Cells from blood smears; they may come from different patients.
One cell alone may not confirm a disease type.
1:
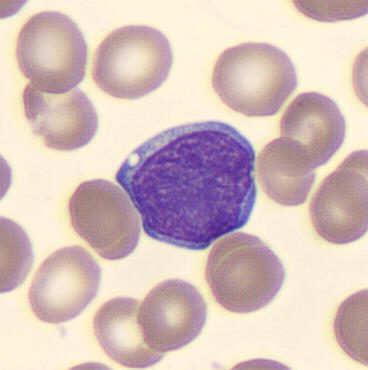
Lymphoblast.
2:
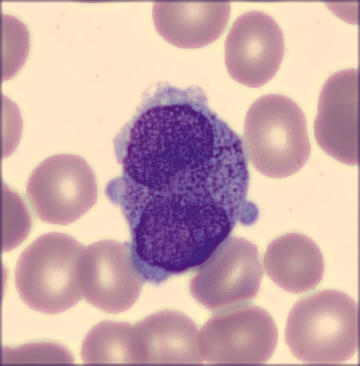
Acute promyelocytic leukemia (AML-M3) cell.
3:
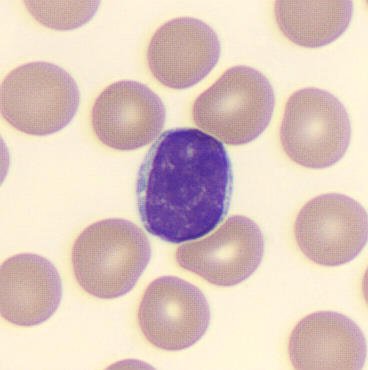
Chronic lymphocytic leukemia cell.